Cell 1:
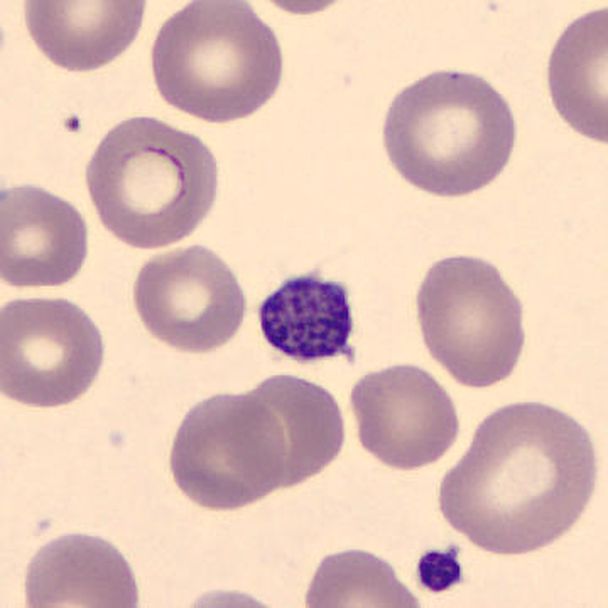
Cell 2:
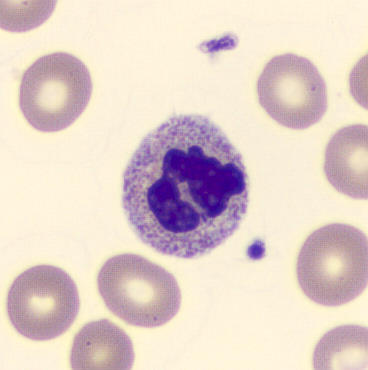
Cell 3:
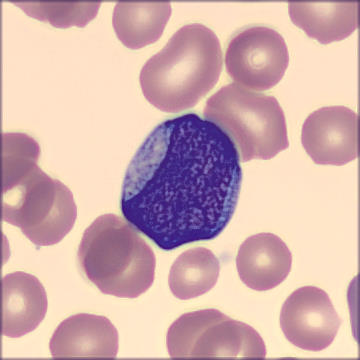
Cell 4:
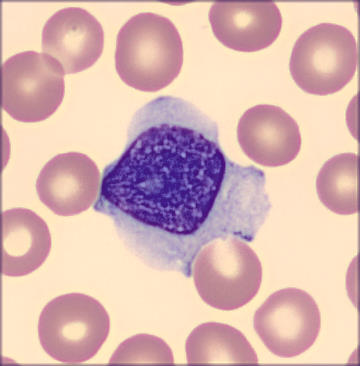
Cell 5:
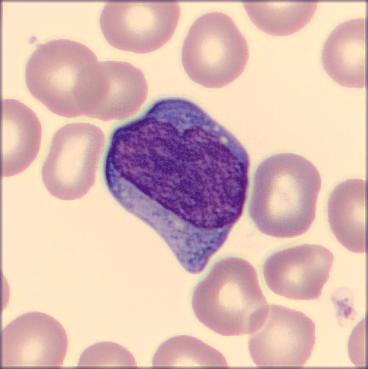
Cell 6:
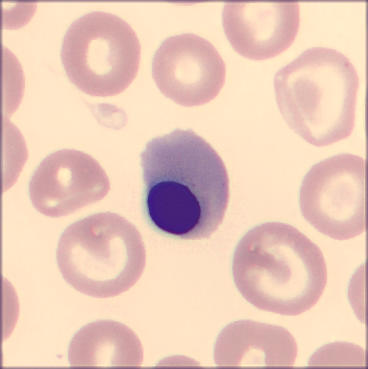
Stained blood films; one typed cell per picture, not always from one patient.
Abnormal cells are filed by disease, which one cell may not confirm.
Cell 1: giant platelet
Cell 2: neutrophil
Cell 3: lymphoblast
Cell 4: marginal zone lymphoma cell
Cell 5: hyperbasophilic/activated lymphocyte
Cell 6: erythroblast